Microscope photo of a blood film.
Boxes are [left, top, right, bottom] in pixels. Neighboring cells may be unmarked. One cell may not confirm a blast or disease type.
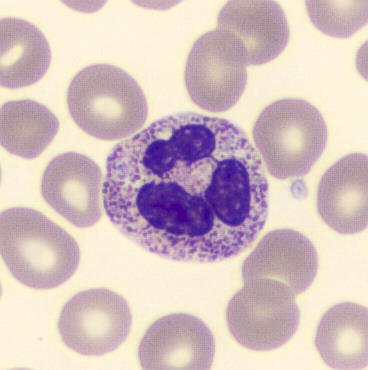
Neutrophil: [99, 108, 272, 265]